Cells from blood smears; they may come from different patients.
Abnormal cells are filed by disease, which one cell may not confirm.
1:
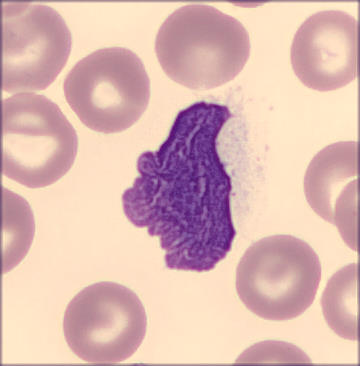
Lysed cell.
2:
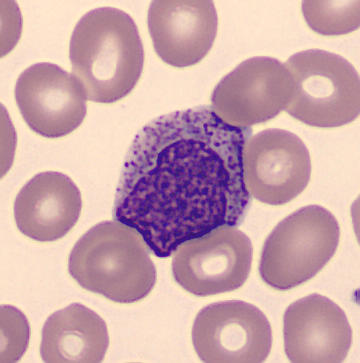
Myelocyte.
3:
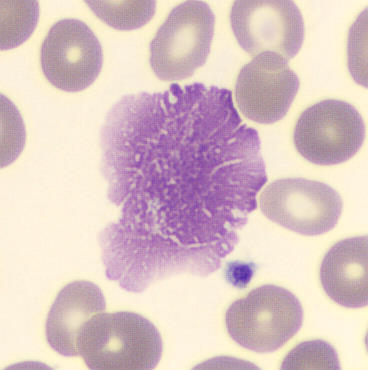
Lysed cell.
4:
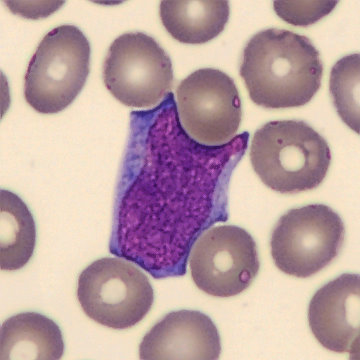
Undifferentiated blast.